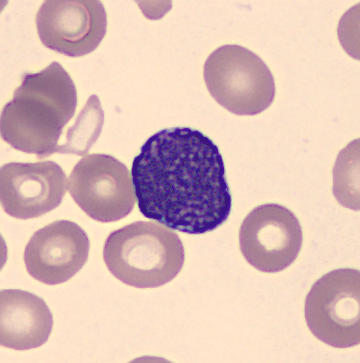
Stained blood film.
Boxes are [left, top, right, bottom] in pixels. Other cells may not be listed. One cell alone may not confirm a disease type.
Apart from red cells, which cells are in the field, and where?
Lymphoblast: [128, 123, 232, 235]